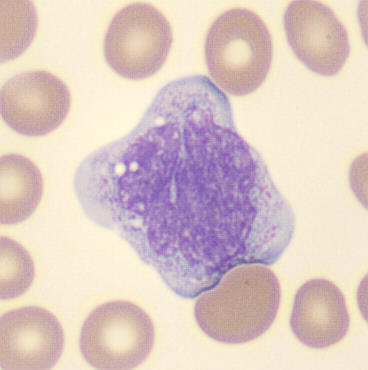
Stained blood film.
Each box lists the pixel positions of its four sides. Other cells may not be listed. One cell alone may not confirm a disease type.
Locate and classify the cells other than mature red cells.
Monocyte: left=87, top=69, right=293, bottom=301